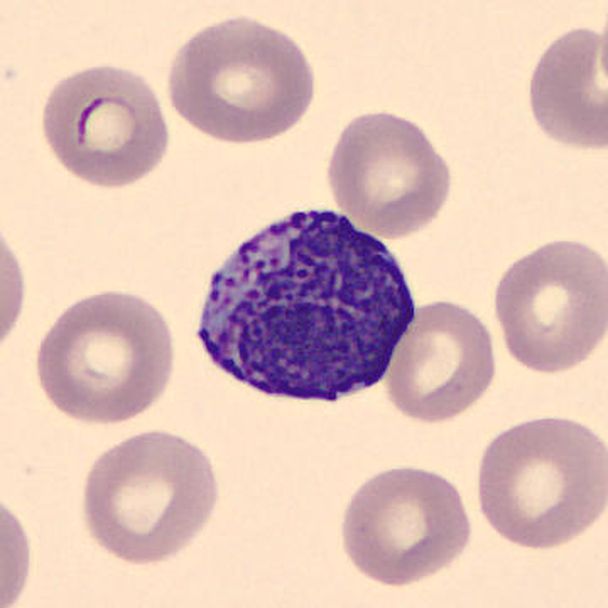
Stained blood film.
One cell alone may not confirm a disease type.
This is a basophil.